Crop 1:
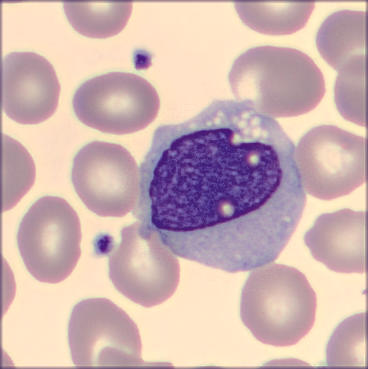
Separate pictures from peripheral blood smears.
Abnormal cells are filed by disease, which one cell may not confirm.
Monocyte.
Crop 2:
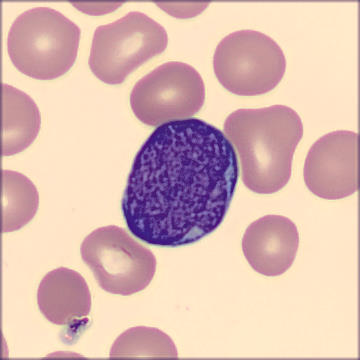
Undifferentiated blast.
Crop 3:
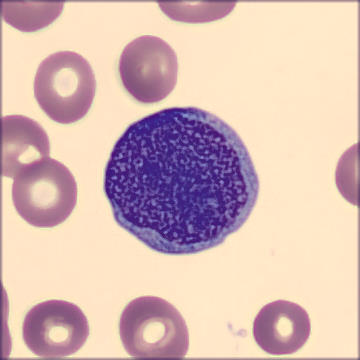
Acute promyelocytic leukemia (AML-M3) cell.